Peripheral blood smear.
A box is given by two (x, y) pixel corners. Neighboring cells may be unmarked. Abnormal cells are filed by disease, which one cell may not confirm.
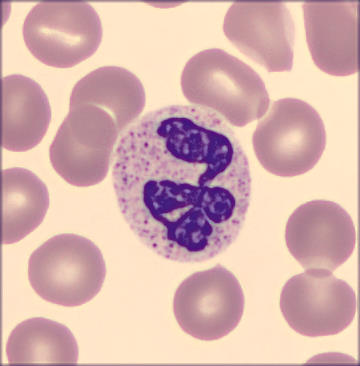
(111, 103)-(253, 265): neutrophil